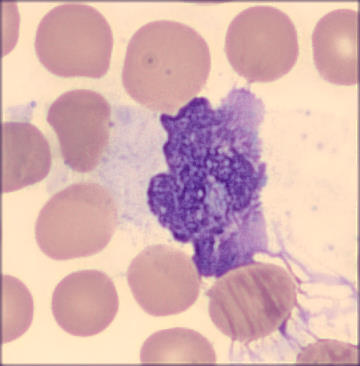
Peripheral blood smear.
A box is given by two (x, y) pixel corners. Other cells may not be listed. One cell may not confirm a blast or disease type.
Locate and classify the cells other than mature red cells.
Lysed cell: (143, 88)-(271, 282)